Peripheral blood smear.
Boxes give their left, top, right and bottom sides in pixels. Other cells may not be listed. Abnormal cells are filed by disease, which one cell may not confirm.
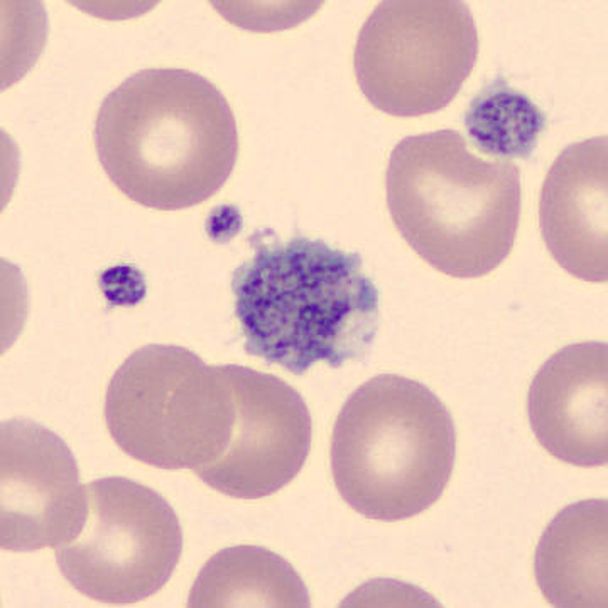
left=230, top=231, right=379, bottom=375: giant platelet